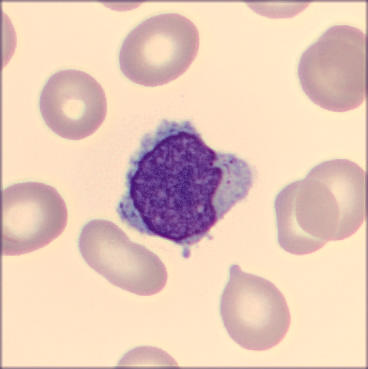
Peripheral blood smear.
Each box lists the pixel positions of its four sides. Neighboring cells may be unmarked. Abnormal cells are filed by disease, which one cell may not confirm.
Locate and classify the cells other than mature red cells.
Large granular lymphocyte: left=117, top=116, right=249, bottom=248